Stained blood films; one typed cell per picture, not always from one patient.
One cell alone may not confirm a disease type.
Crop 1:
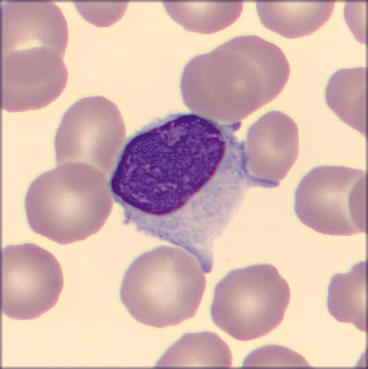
Hyperbasophilic/activated lymphocyte.
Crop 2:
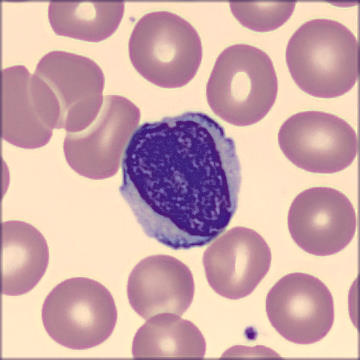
Chronic lymphocytic leukemia cell.